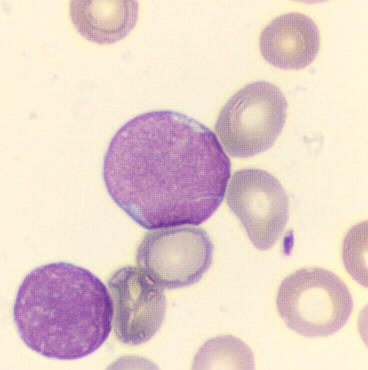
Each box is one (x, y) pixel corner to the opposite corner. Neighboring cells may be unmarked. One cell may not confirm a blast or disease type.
Stained blood film.
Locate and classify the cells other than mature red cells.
Lymphoblast: (11, 257) to (115, 361)
Lymphoblast: (101, 107) to (233, 232)